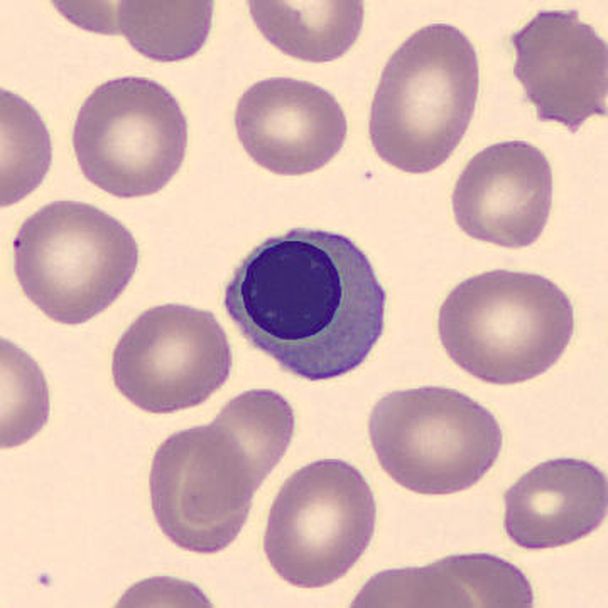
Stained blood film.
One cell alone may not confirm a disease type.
Erythroblast.